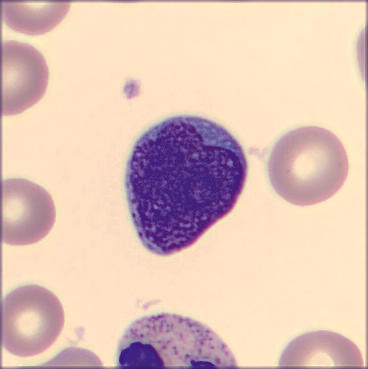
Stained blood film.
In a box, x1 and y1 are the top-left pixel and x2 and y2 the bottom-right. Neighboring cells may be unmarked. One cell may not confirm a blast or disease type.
Neutrophil: x1=110 y1=311 x2=242 y2=368
Lymphoblast: x1=122 y1=114 x2=248 y2=256